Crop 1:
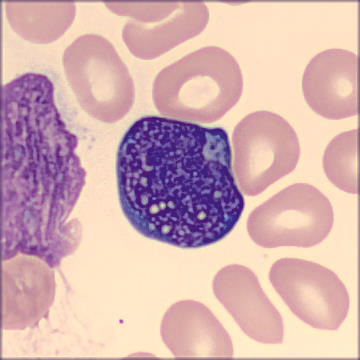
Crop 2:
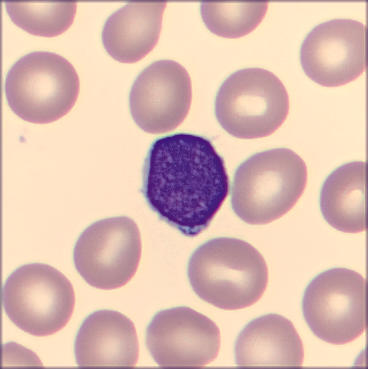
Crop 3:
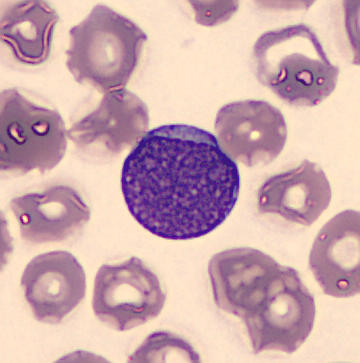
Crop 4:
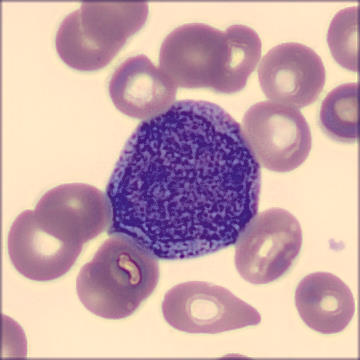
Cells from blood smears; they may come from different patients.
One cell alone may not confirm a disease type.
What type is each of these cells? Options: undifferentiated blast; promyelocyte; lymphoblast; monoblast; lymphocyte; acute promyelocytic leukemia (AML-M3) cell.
Crop 1: undifferentiated blast
Crop 2: lymphocyte
Crop 3: undifferentiated blast
Crop 4: acute promyelocytic leukemia (AML-M3) cell